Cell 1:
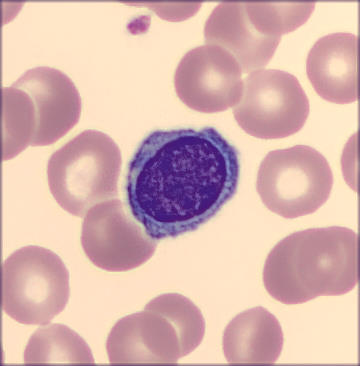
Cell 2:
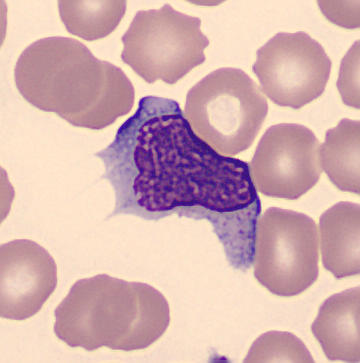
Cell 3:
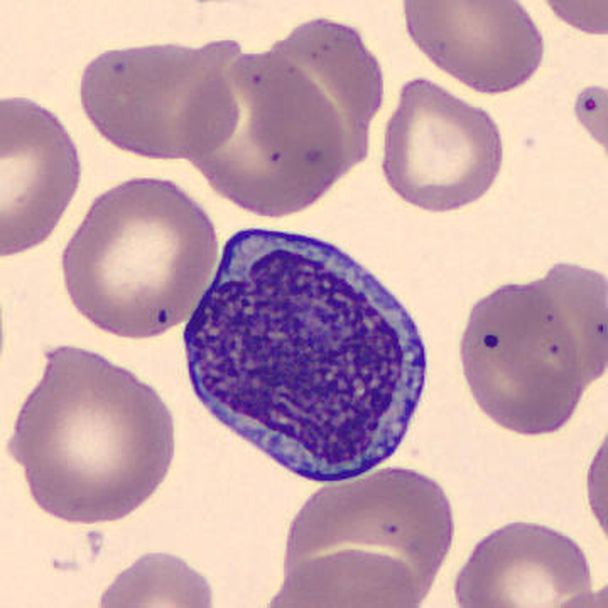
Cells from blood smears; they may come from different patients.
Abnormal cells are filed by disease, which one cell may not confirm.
Cell 1: lymphocyte
Cell 2: large granular lymphocyte
Cell 3: myeloblast